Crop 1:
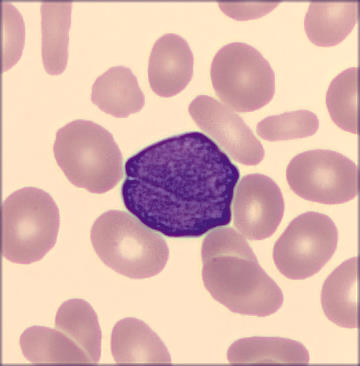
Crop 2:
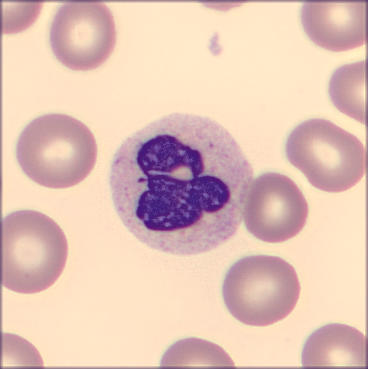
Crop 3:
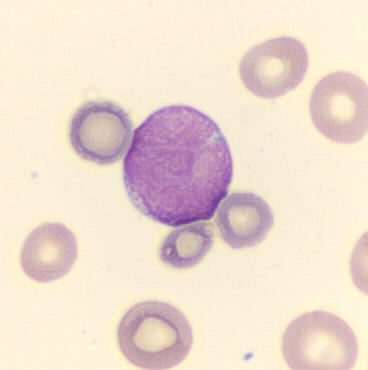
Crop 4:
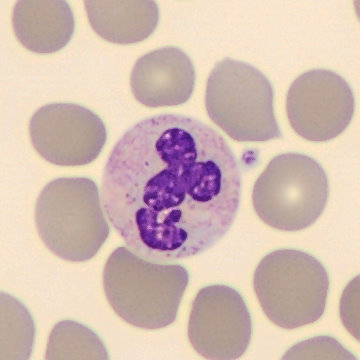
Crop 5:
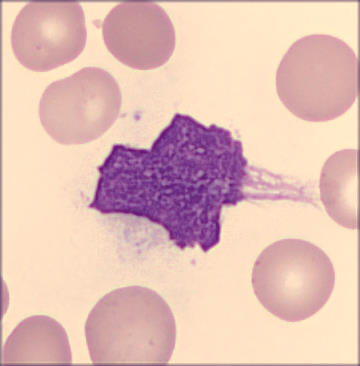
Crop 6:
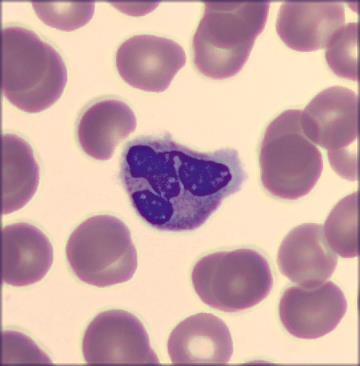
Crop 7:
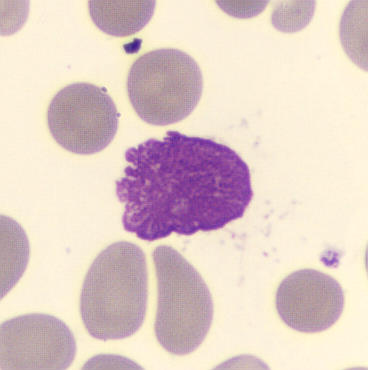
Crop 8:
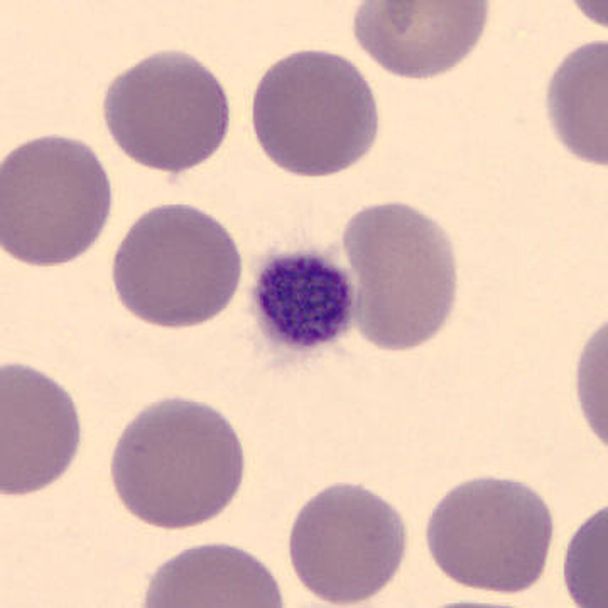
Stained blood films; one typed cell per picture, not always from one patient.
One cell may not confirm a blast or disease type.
Crop 1: lymphoblast
Crop 2: neutrophil
Crop 3: lymphoblast
Crop 4: neutrophil
Crop 5: lysed cell
Crop 6: neutrophil
Crop 7: lysed cell
Crop 8: giant platelet